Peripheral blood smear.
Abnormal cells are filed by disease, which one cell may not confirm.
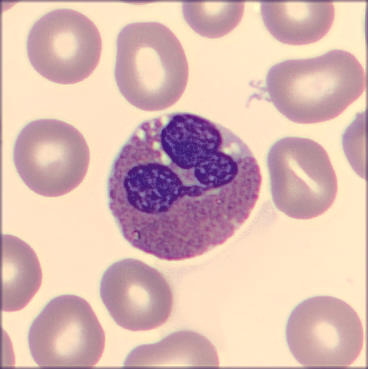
Eosinophil.